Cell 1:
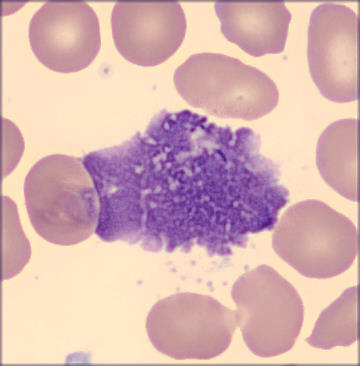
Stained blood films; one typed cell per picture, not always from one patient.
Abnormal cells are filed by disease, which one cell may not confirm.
Lysed cell.
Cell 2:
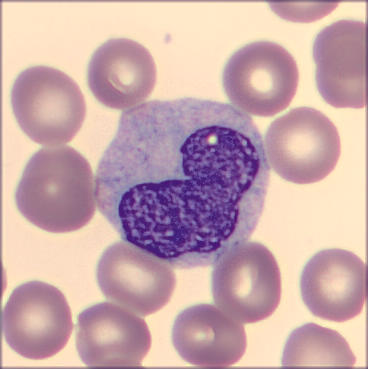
Monocyte.
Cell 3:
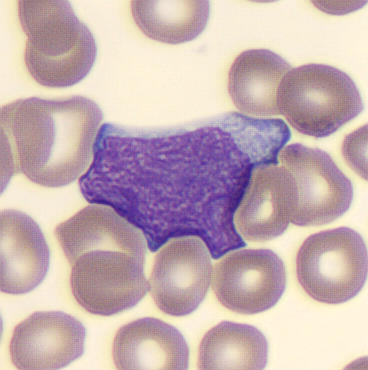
Myeloblast.